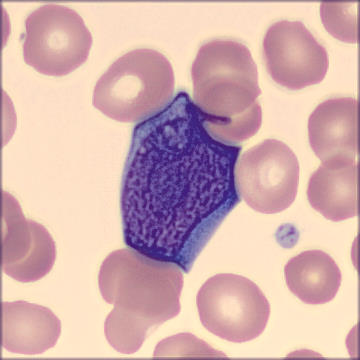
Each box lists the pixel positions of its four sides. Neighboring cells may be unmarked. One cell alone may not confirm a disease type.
Peripheral blood smear.
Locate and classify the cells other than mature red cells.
Lymphoblast: left=116, top=92, right=245, bottom=271